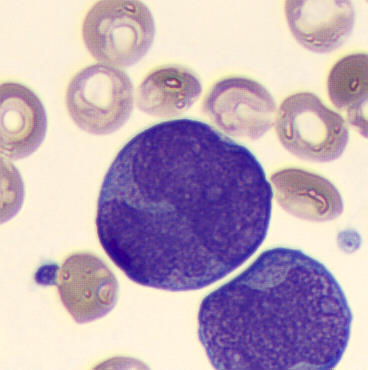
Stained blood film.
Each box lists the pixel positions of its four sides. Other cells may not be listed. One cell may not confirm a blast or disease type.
Acute promyelocytic leukemia (AML-M3) cell: left=90, top=115, right=273, bottom=296
Acute promyelocytic leukemia (AML-M3) cell: left=193, top=244, right=356, bottom=370